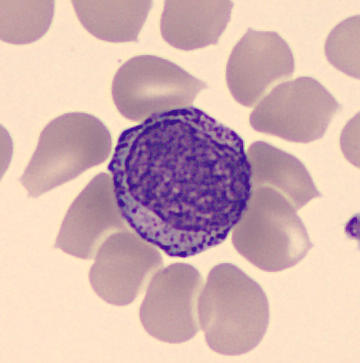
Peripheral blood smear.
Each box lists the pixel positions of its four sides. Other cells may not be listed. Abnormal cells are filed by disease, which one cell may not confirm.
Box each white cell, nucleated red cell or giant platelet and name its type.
Myelocyte: left=108, top=103, right=252, bottom=256